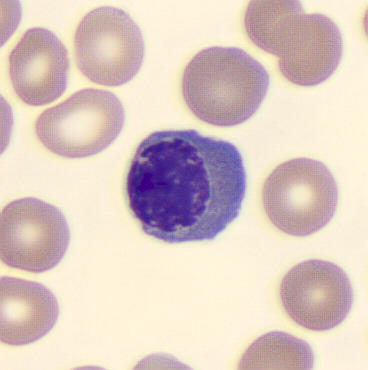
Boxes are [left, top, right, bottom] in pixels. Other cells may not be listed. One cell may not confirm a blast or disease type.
Blood smear, cell morphology.
[123, 124, 250, 246]: erythroblast